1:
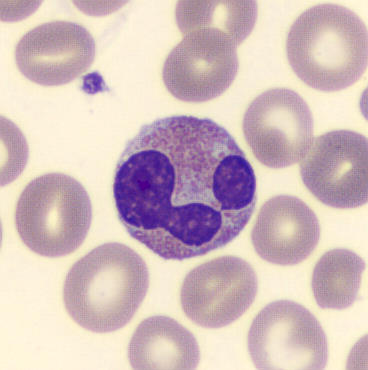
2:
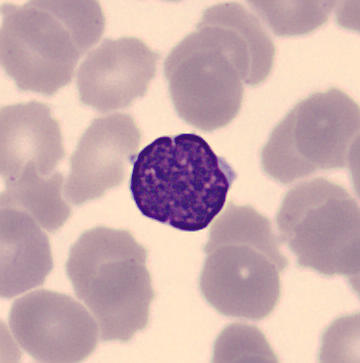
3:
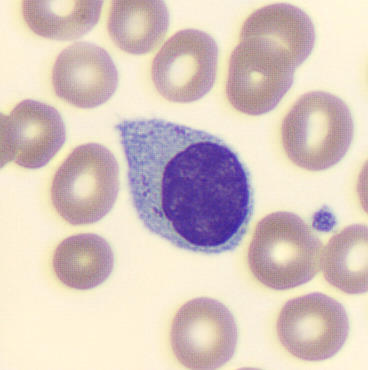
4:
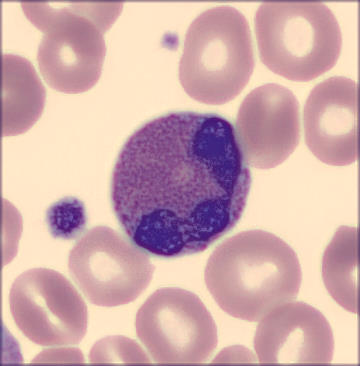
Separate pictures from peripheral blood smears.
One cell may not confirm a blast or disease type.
1: eosinophil
2: follicular lymphoma cell
3: large granular lymphocyte
4: eosinophil